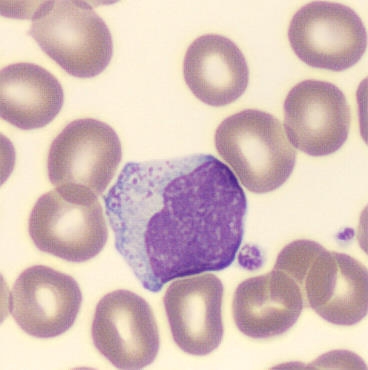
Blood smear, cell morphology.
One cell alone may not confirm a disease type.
This is a large granular lymphocyte.